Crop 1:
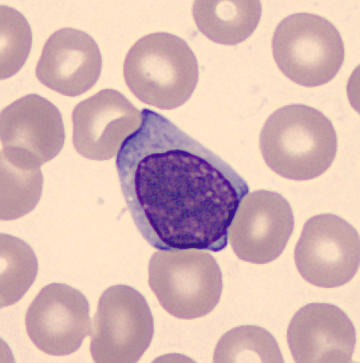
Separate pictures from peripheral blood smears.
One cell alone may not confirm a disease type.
Hyperbasophilic/activated lymphocyte.
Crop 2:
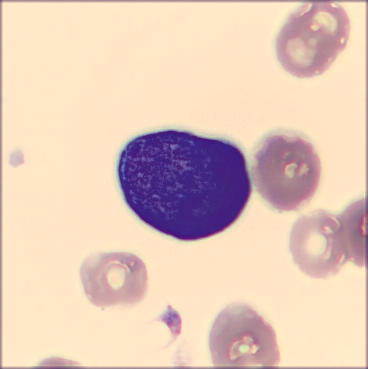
Lymphoblast.
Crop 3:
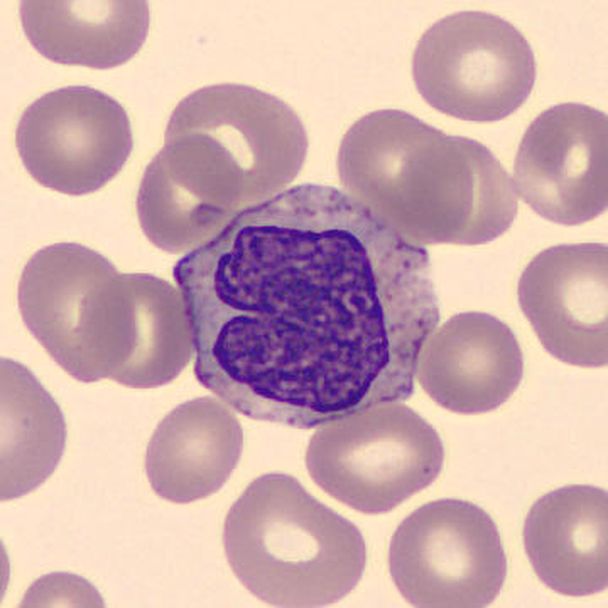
Metamyelocyte.
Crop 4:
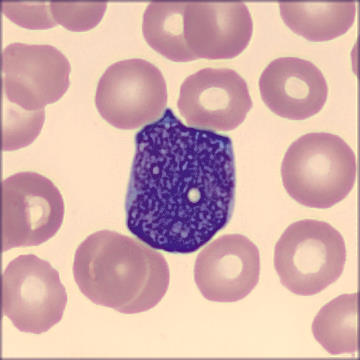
Undifferentiated blast.
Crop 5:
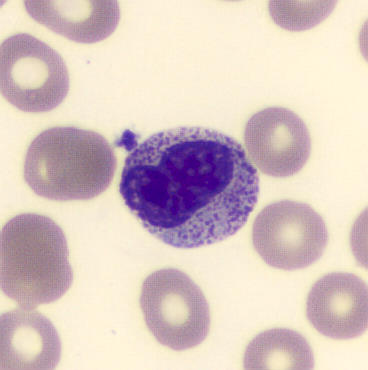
Metamyelocyte.
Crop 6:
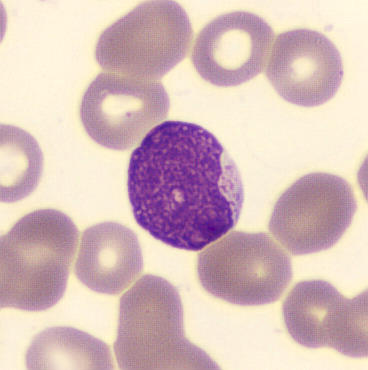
Myeloblast.